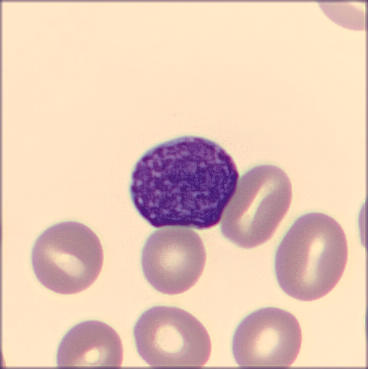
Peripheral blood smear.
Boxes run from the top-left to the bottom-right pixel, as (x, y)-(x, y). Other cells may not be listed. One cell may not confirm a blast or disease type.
Lymphoblast: (128, 135)-(239, 229)